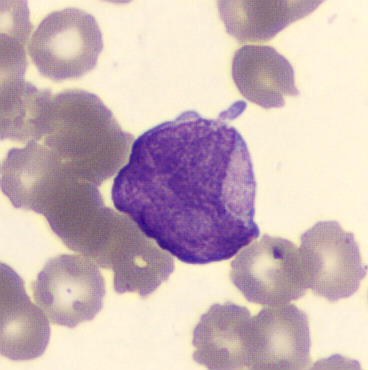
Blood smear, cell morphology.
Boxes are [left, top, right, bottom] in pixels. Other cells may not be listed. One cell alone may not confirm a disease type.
[113, 107, 261, 268]: acute promyelocytic leukemia (AML-M3) cell